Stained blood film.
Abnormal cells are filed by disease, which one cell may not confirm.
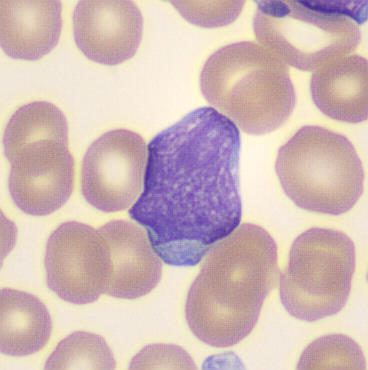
Undifferentiated blast.